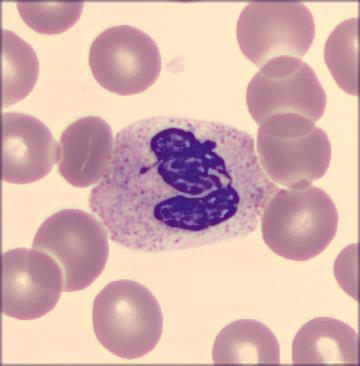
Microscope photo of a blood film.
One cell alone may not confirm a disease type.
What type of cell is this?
Neutrophil.